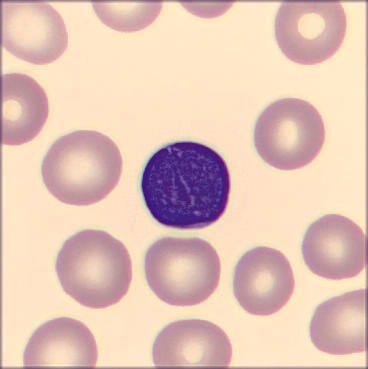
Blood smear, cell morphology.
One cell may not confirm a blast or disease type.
Cell type: follicular lymphoma cell.